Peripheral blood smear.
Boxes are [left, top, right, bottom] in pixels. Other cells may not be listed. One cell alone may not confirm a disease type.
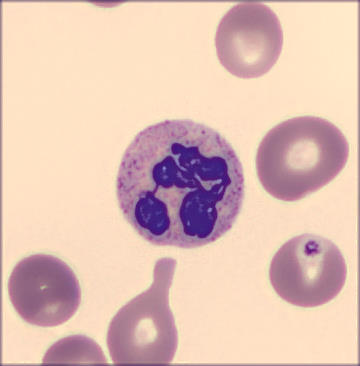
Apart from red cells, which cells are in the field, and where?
Neutrophil: [114, 118, 247, 251]